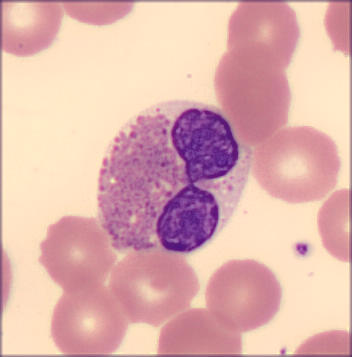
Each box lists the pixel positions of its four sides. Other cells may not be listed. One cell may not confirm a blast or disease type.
Stained blood film.
Eosinophil: left=96, top=97, right=252, bottom=254